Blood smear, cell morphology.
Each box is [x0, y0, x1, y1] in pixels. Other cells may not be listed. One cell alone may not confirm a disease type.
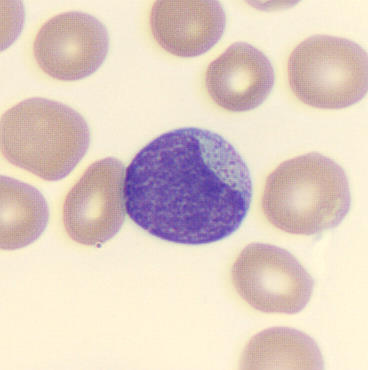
[120, 122, 256, 250]: myeloblast